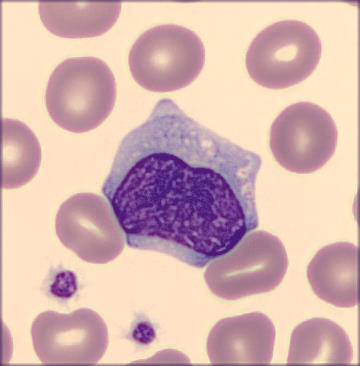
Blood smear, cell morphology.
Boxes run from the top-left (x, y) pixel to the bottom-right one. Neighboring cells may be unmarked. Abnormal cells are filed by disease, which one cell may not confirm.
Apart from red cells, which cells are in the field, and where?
Hyperbasophilic/activated lymphocyte: (101, 102) to (260, 268)